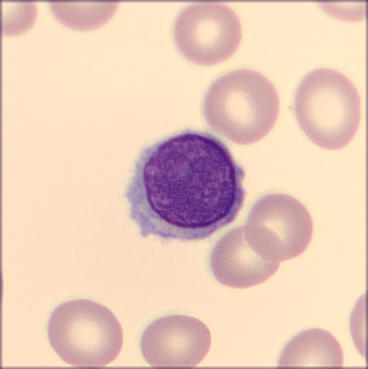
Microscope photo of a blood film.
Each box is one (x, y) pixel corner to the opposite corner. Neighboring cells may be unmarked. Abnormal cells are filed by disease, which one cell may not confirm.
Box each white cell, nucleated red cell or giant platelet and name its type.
Marginal zone lymphoma cell: (126, 128) to (245, 242)